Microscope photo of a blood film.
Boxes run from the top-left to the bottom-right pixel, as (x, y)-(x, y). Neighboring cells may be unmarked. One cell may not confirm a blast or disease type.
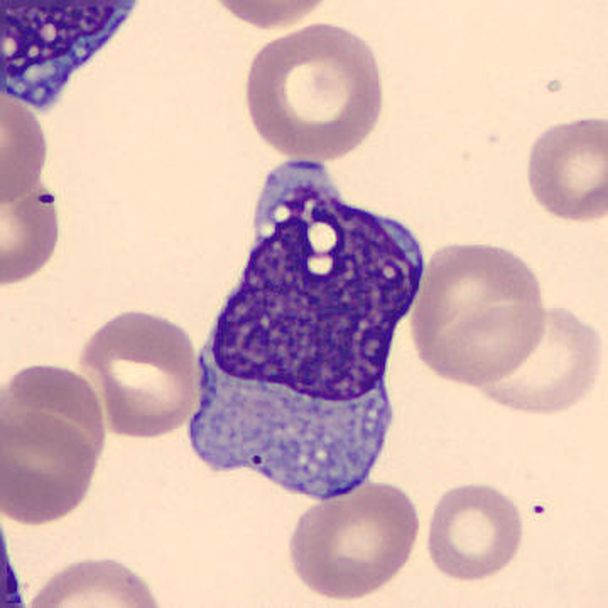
Monoblast: (184, 158)-(425, 501)